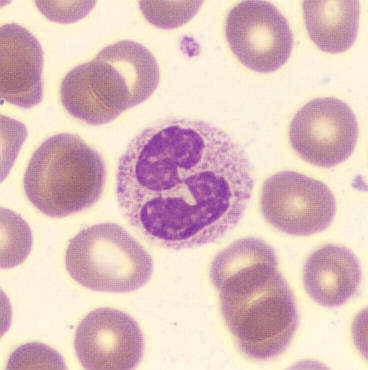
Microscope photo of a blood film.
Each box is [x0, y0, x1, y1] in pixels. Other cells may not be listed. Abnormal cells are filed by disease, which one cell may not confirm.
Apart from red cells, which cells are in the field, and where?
Neutrophil: [114, 114, 255, 252]